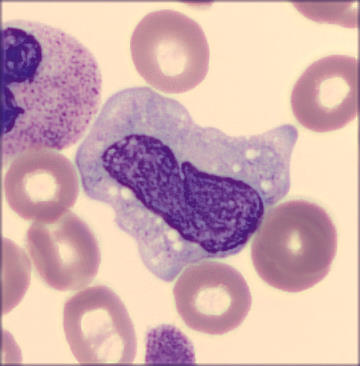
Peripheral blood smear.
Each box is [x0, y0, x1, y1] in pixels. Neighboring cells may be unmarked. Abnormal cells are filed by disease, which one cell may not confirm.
[0, 16, 102, 158]: neutrophil
[75, 86, 278, 285]: monocyte